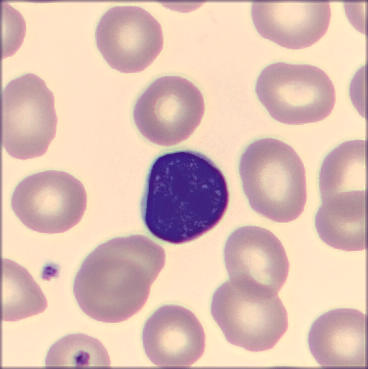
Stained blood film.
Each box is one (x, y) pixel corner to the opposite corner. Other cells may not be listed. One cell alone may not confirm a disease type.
Chronic lymphocytic leukemia cell: (138, 147) to (230, 243)